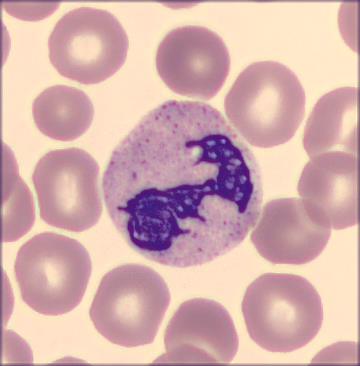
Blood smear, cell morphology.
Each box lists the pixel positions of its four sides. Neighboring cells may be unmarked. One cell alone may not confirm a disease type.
left=101, top=100, right=262, bottom=270: neutrophil